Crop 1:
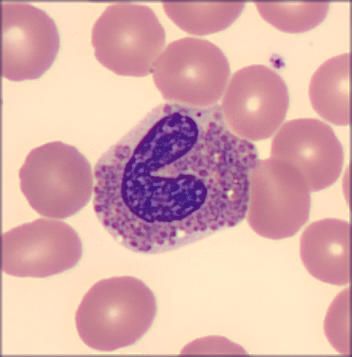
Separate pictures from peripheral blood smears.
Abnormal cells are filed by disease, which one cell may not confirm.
Eosinophil.
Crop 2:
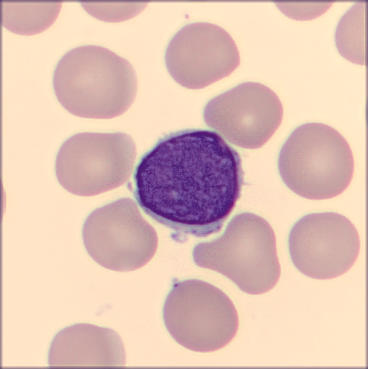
Follicular lymphoma cell.